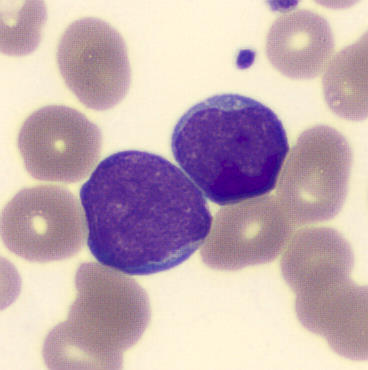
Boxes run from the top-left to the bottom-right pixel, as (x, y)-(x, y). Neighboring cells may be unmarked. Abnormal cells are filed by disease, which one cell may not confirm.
Stained blood film.
Myeloblast: (76, 147)-(210, 277)
Myeloblast: (171, 89)-(287, 204)